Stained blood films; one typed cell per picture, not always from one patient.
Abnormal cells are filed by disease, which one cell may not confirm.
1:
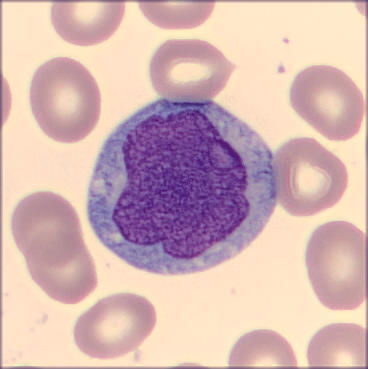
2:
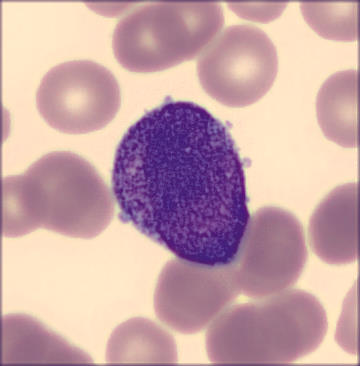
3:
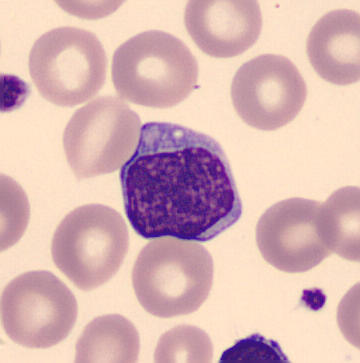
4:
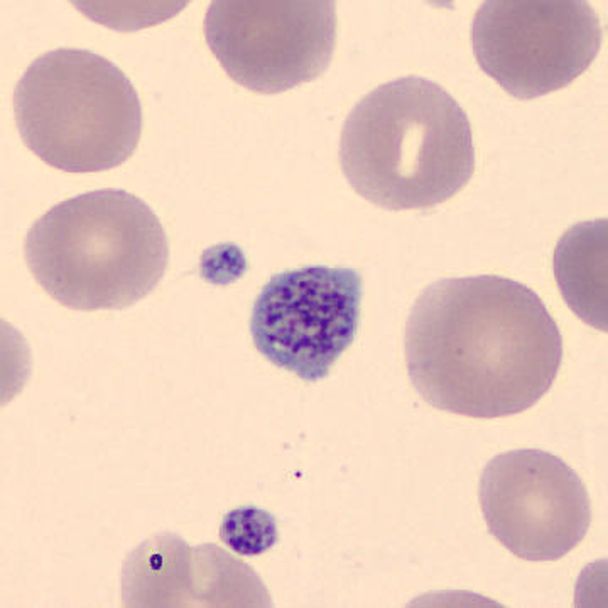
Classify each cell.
1: monoblast
2: acute promyelocytic leukemia (AML-M3) cell
3: chronic lymphocytic leukemia cell
4: giant platelet